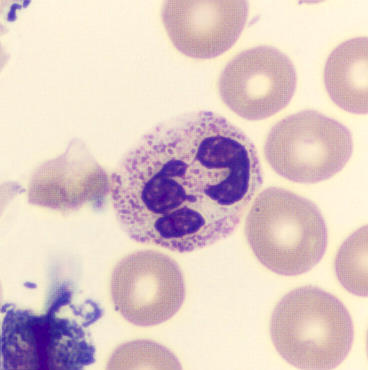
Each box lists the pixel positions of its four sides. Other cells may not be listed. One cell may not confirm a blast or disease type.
Stained blood film.
left=110, top=107, right=262, bottom=254: neutrophil